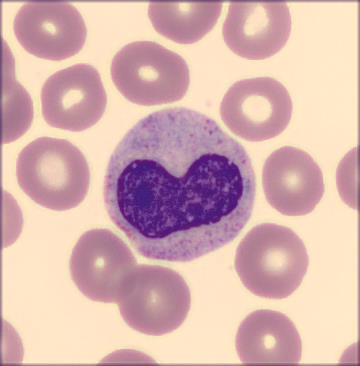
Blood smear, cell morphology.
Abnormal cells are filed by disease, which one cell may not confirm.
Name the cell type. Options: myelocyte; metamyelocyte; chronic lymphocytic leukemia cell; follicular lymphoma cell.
Metamyelocyte.